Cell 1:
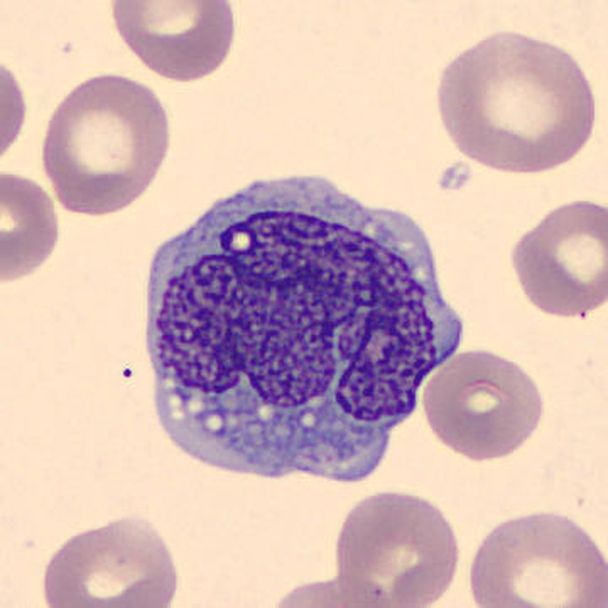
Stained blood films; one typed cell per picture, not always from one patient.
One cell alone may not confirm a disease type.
Monoblast.
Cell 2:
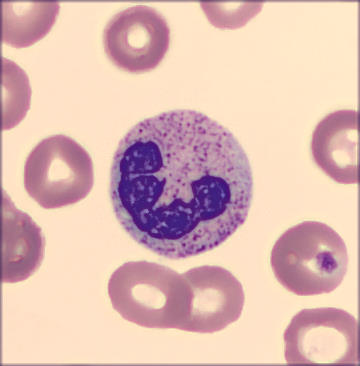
Neutrophil.
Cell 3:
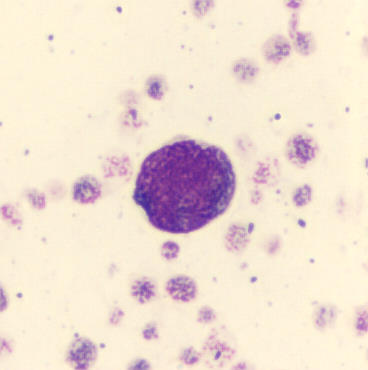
Sézary cell.
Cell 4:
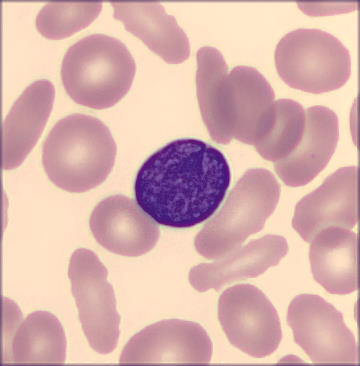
Lymphoblast.
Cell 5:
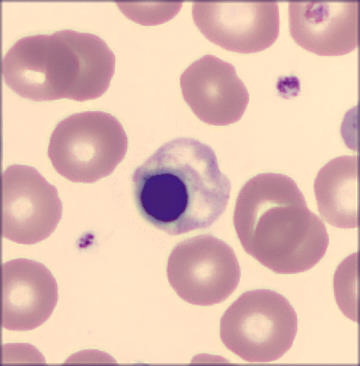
Erythroblast.
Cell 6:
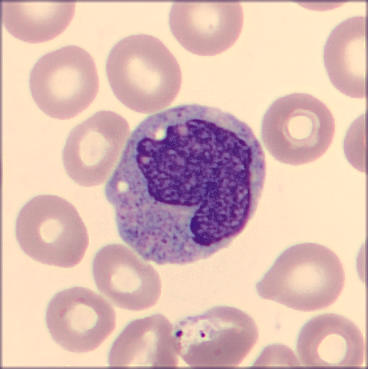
Monocyte.